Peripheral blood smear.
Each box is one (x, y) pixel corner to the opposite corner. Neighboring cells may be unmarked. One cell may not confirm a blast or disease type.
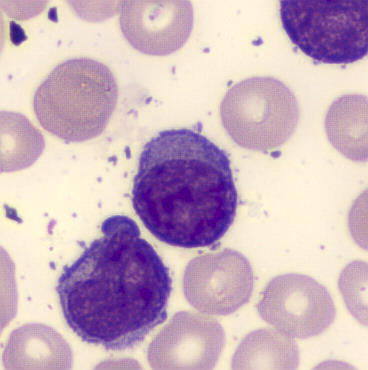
Lymphoblast: (54, 214) to (174, 352)
Lymphoblast: (130, 125) to (241, 250)